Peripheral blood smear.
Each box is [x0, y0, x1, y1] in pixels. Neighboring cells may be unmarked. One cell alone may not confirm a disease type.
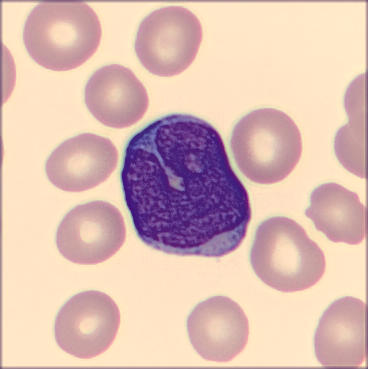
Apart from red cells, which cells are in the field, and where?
Lymphoblast: [118, 111, 253, 260]